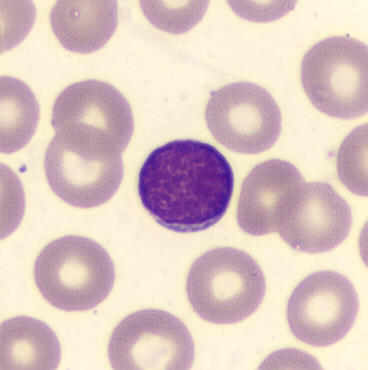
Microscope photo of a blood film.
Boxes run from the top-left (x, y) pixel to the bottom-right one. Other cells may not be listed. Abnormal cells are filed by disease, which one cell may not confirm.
(137, 135) to (234, 234): lymphocyte